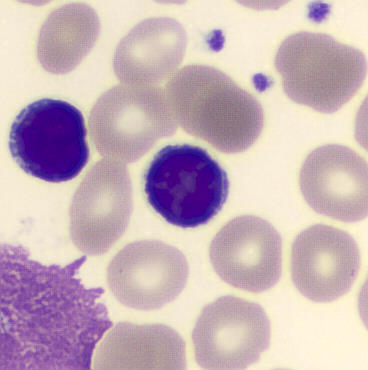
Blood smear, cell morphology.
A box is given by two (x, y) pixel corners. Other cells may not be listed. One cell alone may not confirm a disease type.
(0, 248)-(115, 370): lysed cell
(4, 94)-(93, 183): chronic lymphocytic leukemia cell
(139, 140)-(232, 229): chronic lymphocytic leukemia cell
3 cells are marked: chronic lymphocytic leukemia cell (2) and lysed cell (1).